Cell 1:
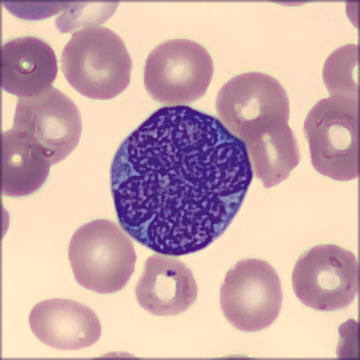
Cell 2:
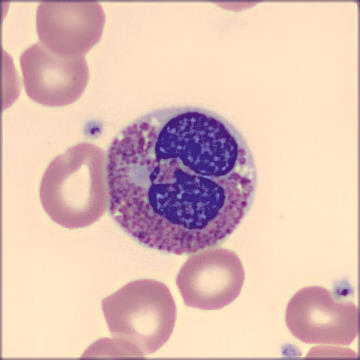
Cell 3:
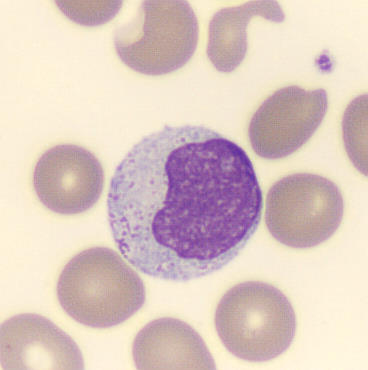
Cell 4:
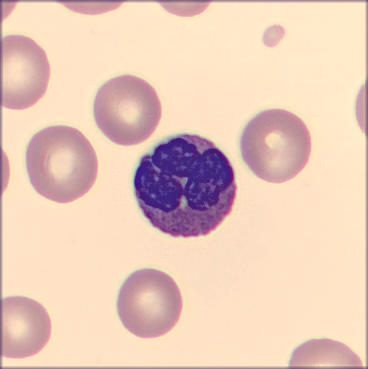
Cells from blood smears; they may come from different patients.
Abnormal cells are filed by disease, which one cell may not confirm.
Cell 1: undifferentiated blast
Cell 2: eosinophil
Cell 3: large granular lymphocyte
Cell 4: eosinophil